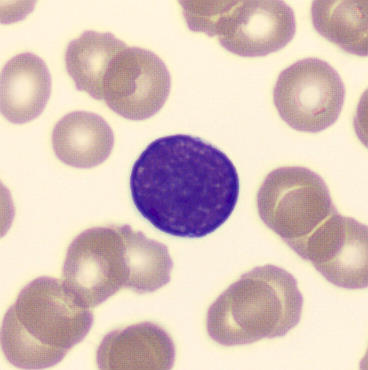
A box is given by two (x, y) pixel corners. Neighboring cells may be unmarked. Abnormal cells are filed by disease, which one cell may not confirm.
Blood smear, cell morphology.
(127, 130)-(242, 240): mantle cell lymphoma cell